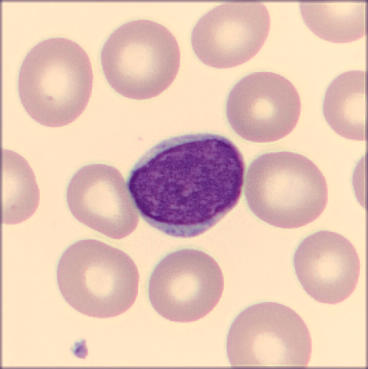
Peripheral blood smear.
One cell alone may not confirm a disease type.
The cell is a lymphocyte.